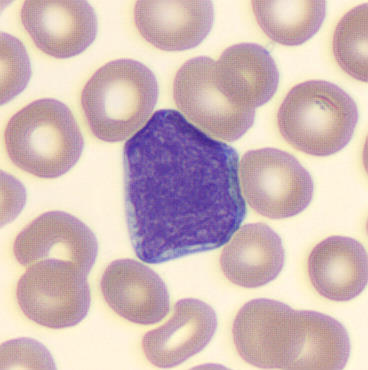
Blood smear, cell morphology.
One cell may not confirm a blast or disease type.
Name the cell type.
Mantle cell lymphoma cell.